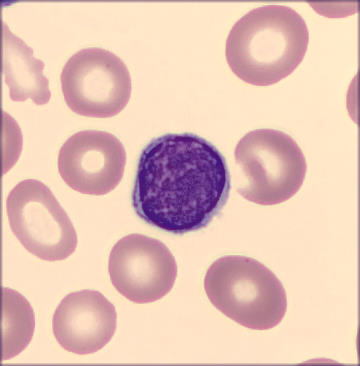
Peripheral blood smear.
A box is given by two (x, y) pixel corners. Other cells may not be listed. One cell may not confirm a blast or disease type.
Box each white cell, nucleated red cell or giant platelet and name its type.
Chronic lymphocytic leukemia cell: (128, 131)-(230, 234)